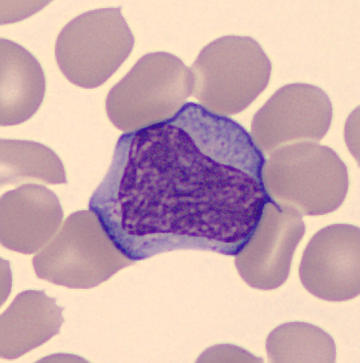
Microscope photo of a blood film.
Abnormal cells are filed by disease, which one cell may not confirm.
Hyperbasophilic/activated lymphocyte.